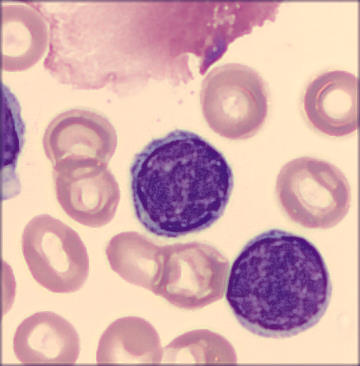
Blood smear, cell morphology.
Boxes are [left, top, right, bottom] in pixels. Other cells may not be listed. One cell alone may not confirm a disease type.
Chronic lymphocytic leukemia cell: [127, 126, 236, 239]
Chronic lymphocytic leukemia cell: [225, 227, 331, 339]